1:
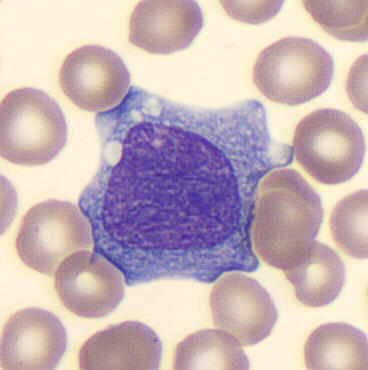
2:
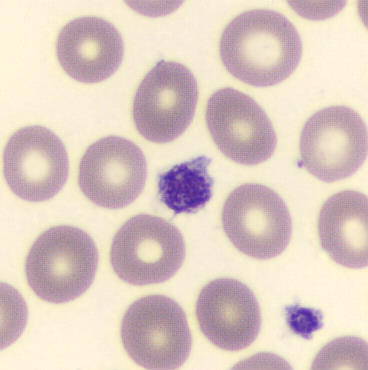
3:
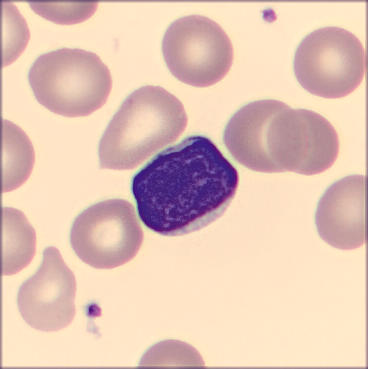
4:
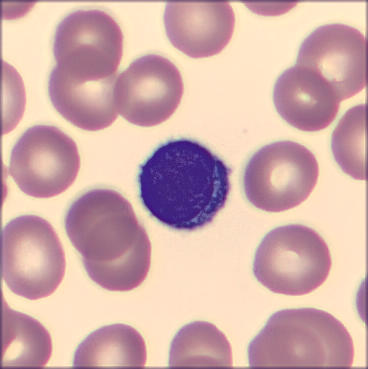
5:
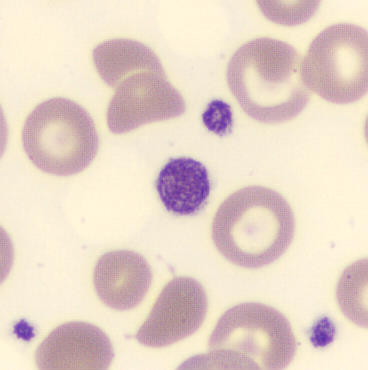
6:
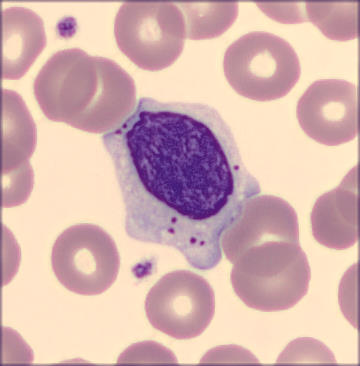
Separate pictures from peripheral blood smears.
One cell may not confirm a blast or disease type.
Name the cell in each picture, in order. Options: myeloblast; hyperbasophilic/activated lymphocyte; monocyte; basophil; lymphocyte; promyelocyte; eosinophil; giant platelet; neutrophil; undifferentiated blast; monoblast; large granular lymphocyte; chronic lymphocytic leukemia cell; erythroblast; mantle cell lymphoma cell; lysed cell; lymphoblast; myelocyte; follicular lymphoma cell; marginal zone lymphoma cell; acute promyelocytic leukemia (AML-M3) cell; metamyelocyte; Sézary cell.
1: monoblast
2: giant platelet
3: chronic lymphocytic leukemia cell
4: lymphocyte
5: giant platelet
6: large granular lymphocyte